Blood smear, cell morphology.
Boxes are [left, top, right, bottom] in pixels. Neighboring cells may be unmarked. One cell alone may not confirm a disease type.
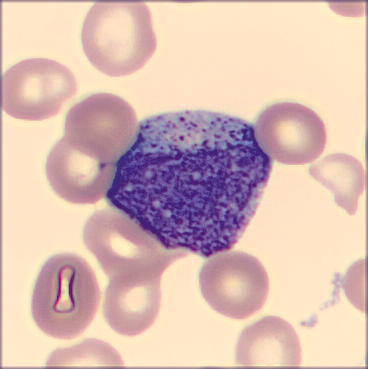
[102, 106, 273, 259]: promyelocyte